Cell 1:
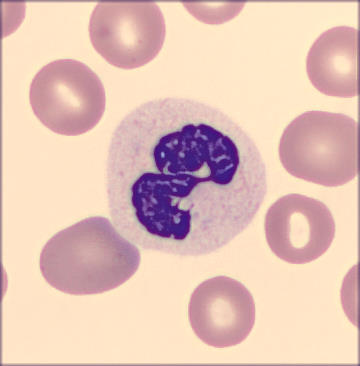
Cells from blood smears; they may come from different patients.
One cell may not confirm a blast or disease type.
Neutrophil.
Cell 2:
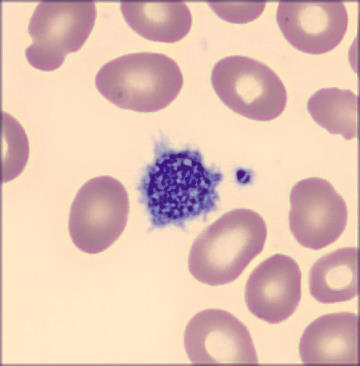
Giant platelet.